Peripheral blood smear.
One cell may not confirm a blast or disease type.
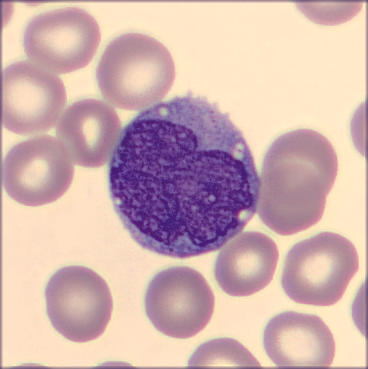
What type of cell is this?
The cell is a monocyte.